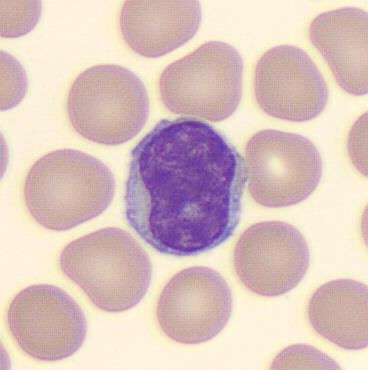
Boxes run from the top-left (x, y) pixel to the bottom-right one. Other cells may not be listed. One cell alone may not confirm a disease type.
Blood smear, cell morphology.
(122, 116) to (249, 260): mantle cell lymphoma cell